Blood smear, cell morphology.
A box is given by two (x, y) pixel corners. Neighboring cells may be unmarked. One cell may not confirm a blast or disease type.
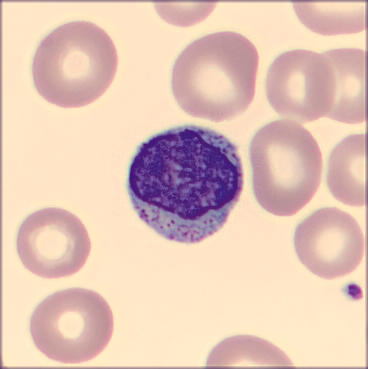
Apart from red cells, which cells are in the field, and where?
Large granular lymphocyte: (125, 123)-(245, 244)